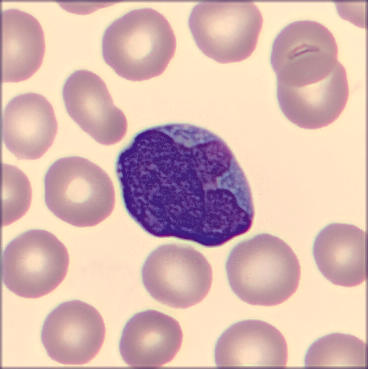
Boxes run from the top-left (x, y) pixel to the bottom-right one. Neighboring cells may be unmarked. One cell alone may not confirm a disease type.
Blood smear, cell morphology.
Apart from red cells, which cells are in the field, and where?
Lymphoblast: (114, 118) to (254, 249)